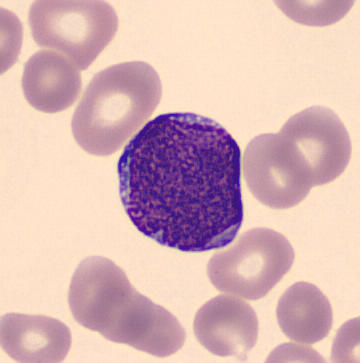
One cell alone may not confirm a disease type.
Microscope photo of a blood film.
The cell is a lymphoblast.